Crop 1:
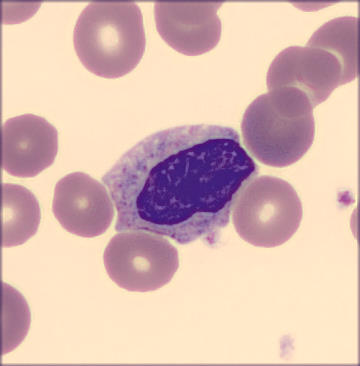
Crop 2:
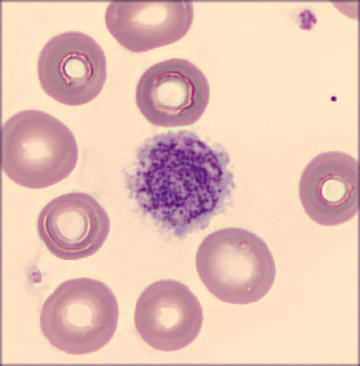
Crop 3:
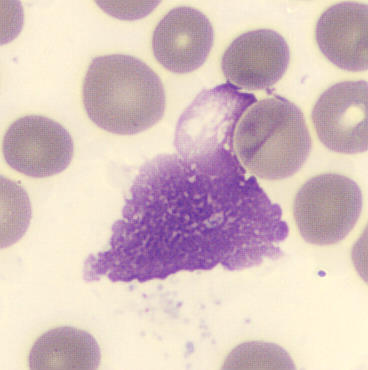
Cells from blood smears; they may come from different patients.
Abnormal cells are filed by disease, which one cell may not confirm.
Crop 1: metamyelocyte
Crop 2: giant platelet
Crop 3: lysed cell